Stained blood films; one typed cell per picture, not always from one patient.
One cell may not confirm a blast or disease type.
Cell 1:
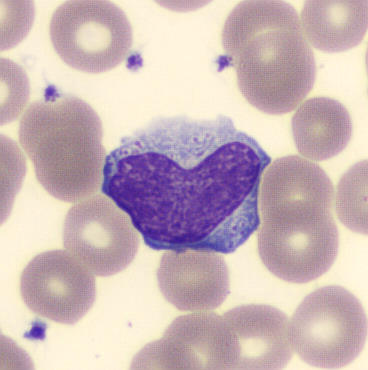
Hyperbasophilic/activated lymphocyte.
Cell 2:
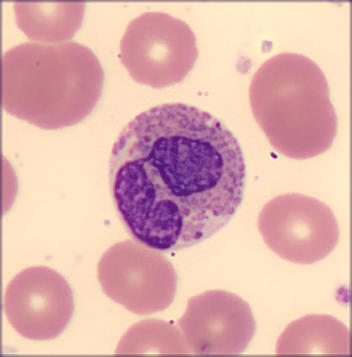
Eosinophil.
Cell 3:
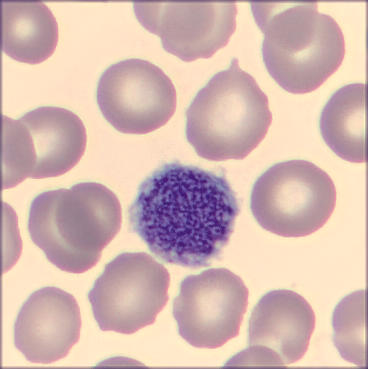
Giant platelet.
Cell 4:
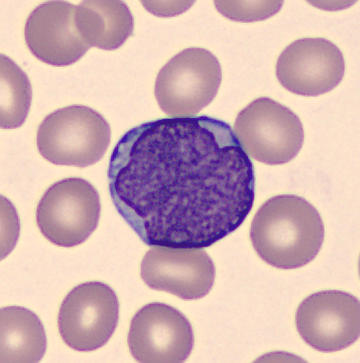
Lymphoblast.